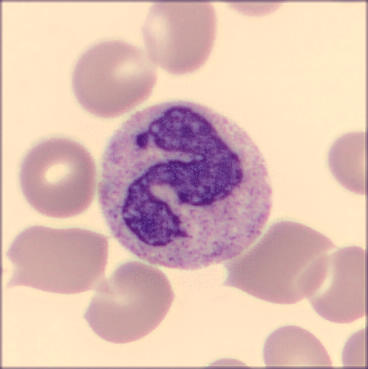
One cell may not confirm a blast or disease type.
Microscope photo of a blood film.
Neutrophil.